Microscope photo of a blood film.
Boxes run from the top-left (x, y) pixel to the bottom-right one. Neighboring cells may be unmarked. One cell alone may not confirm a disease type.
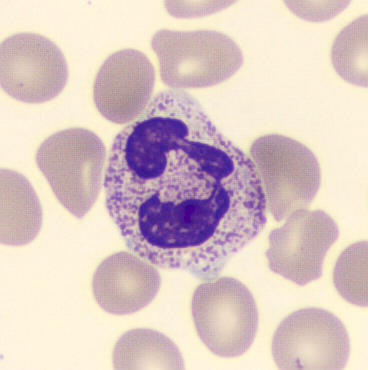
Neutrophil: (100, 87) to (266, 279)